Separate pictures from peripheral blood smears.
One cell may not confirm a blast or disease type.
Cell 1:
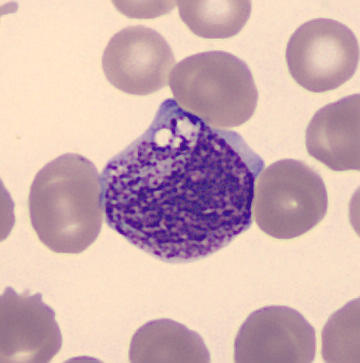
Promyelocyte.
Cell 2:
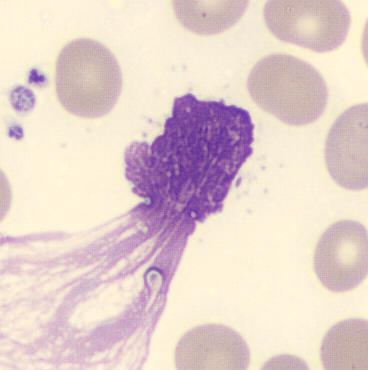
Lysed cell.
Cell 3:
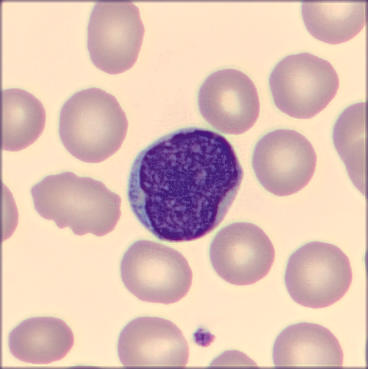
Chronic lymphocytic leukemia cell.
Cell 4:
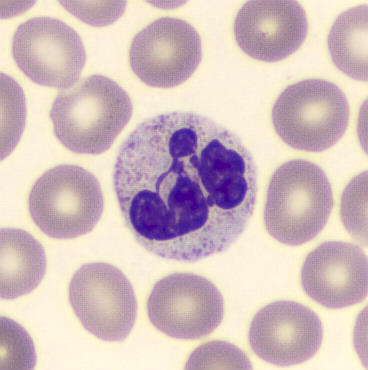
Neutrophil.
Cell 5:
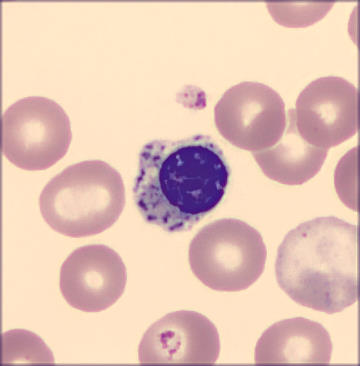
Erythroblast.
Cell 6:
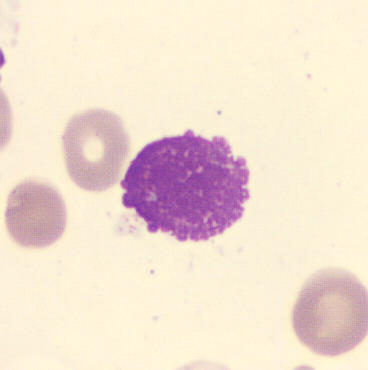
Lysed cell.
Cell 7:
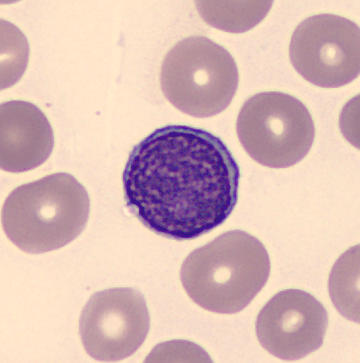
Chronic lymphocytic leukemia cell.
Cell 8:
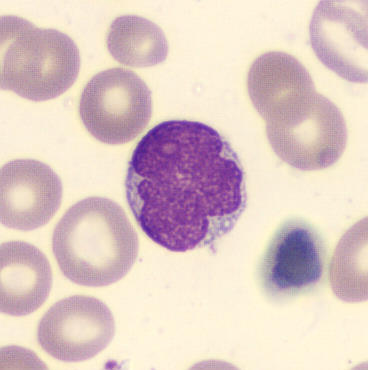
Mantle cell lymphoma cell.